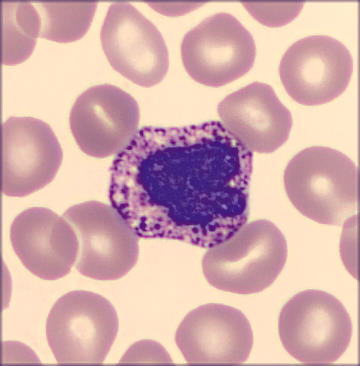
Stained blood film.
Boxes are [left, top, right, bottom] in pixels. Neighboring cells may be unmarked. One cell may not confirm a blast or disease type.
Basophil: [106, 119, 253, 248]